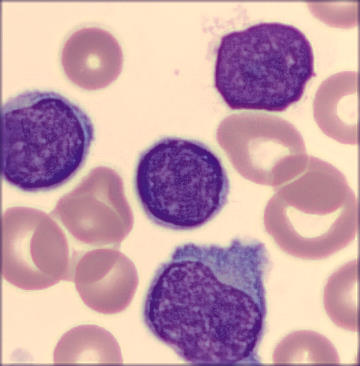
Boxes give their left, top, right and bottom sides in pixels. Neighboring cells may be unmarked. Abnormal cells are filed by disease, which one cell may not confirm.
Blood smear, cell morphology.
Chronic lymphocytic leukemia cell: left=0, top=88, right=94, bottom=192
Chronic lymphocytic leukemia cell: left=132, top=134, right=228, bottom=230
Chronic lymphocytic leukemia cell: left=211, top=20, right=315, bottom=111
3 cells are marked: chronic lymphocytic leukemia cell (3).